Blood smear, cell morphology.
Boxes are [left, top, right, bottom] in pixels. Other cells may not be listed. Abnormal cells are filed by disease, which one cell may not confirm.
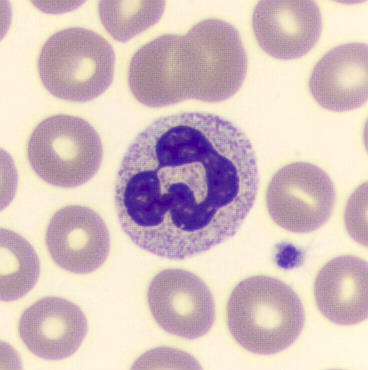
[112, 108, 261, 262]: neutrophil